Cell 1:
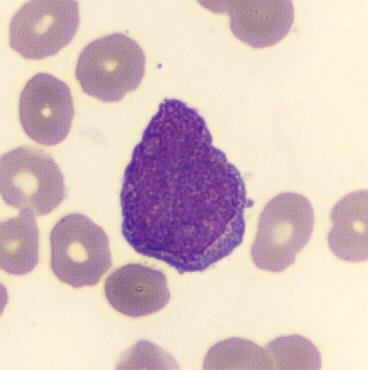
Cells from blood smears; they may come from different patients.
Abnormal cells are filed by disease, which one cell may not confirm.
Acute promyelocytic leukemia (AML-M3) cell.
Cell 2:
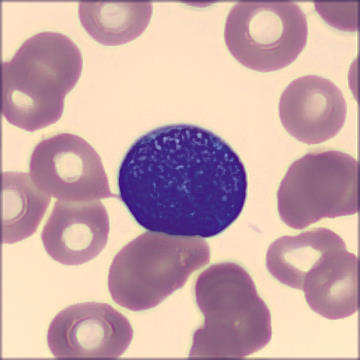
Undifferentiated blast.
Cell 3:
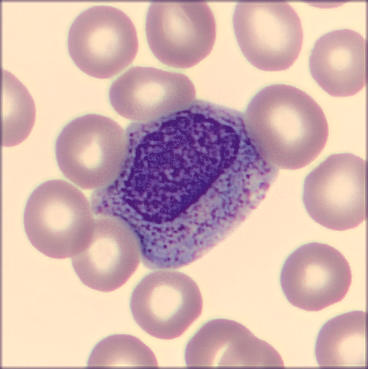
Myelocyte.
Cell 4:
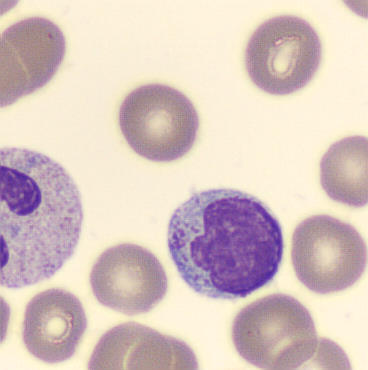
Large granular lymphocyte.
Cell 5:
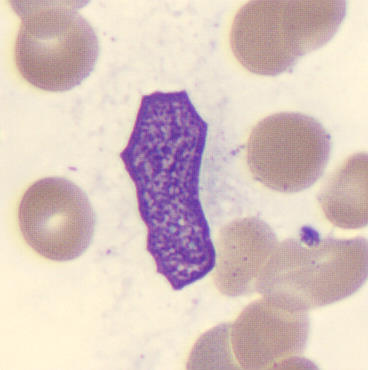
Lysed cell.
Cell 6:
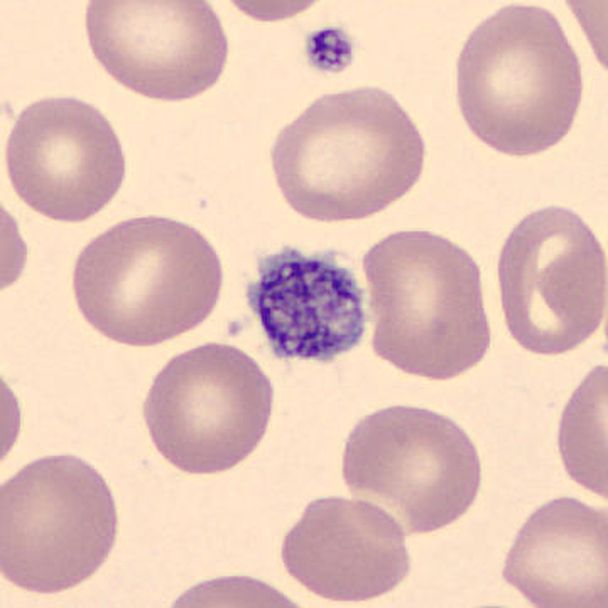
Giant platelet.
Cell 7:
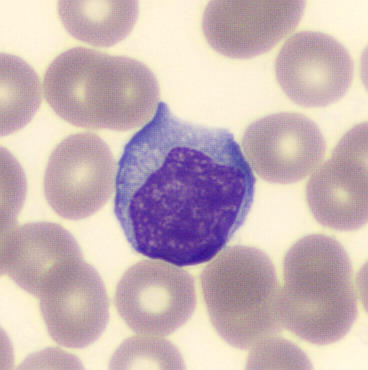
Hyperbasophilic/activated lymphocyte.
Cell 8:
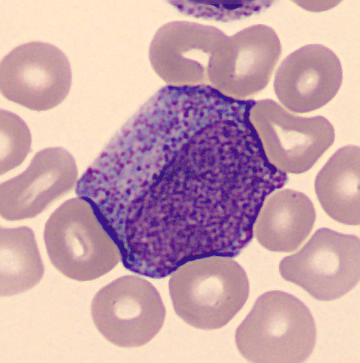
Promyelocyte.